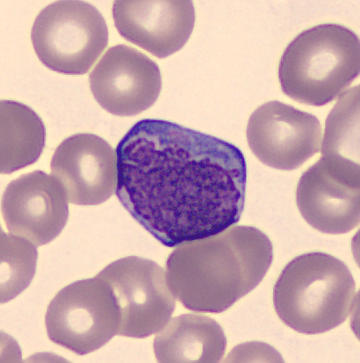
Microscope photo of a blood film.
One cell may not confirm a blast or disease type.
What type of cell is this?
Lymphoblast.